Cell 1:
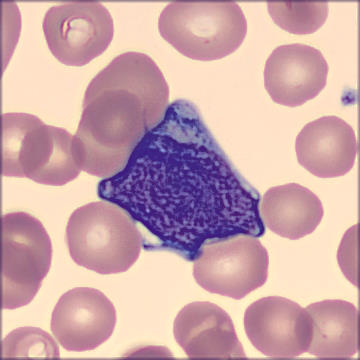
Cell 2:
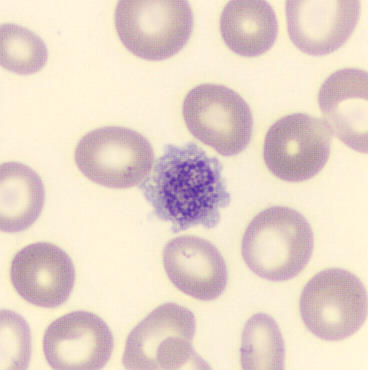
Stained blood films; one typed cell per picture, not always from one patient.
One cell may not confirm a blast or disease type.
Cell 1: lymphoblast
Cell 2: giant platelet